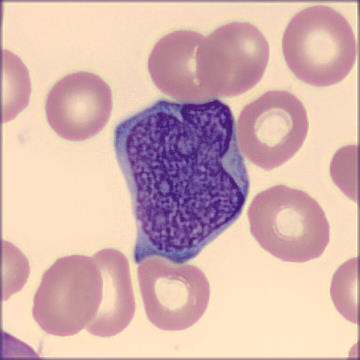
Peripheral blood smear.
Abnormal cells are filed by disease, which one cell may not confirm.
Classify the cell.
This is an undifferentiated blast.